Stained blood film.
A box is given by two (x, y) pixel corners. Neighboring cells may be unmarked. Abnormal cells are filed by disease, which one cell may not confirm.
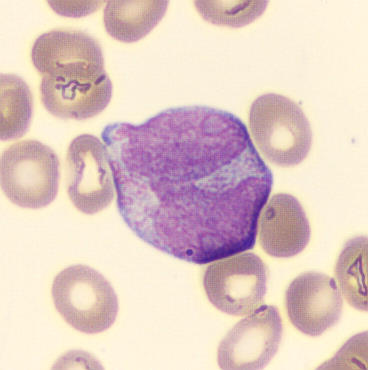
(109, 101)-(275, 268): acute promyelocytic leukemia (AML-M3) cell